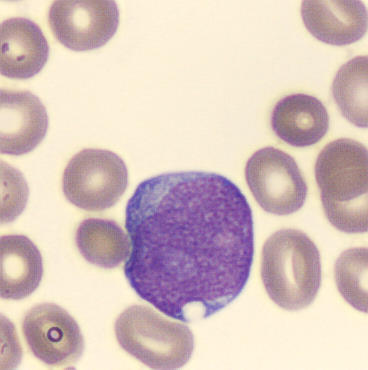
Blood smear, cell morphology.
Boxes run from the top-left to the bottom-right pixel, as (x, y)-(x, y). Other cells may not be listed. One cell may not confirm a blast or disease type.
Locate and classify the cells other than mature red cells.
Undifferentiated blast: (118, 164)-(260, 324)